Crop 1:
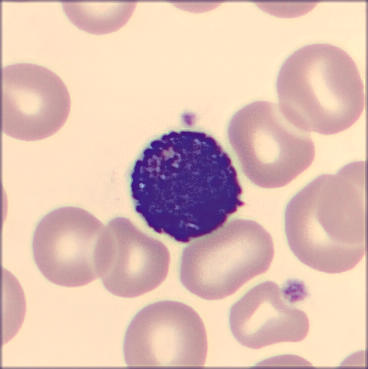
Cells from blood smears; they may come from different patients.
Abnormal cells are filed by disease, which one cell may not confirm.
Basophil.
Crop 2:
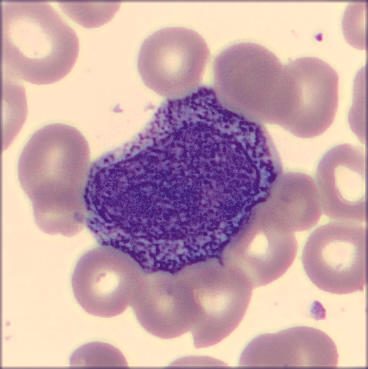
Myeloblast.
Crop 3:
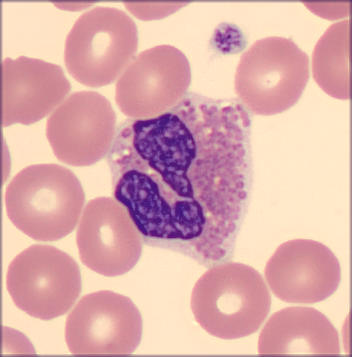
Eosinophil.
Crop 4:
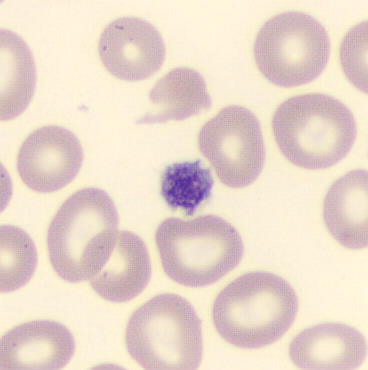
Giant platelet.